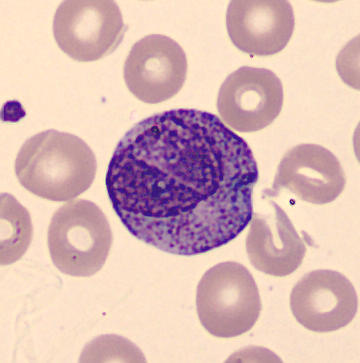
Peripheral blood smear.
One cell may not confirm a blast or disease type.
The cell is a promyelocyte.